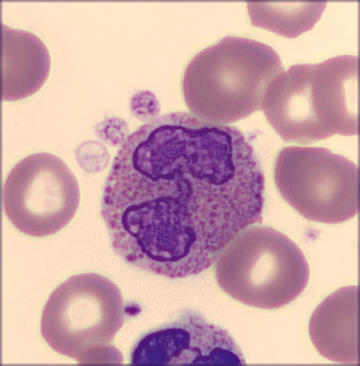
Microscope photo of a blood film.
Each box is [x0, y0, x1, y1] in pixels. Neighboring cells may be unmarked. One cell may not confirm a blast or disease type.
Eosinophil: [100, 109, 265, 280]